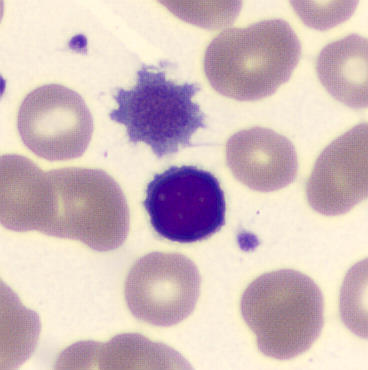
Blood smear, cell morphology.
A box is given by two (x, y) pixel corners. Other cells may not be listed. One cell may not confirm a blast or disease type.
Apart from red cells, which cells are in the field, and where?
Giant platelet: (111, 62)-(204, 158)
Lymphocyte: (141, 161)-(227, 243)